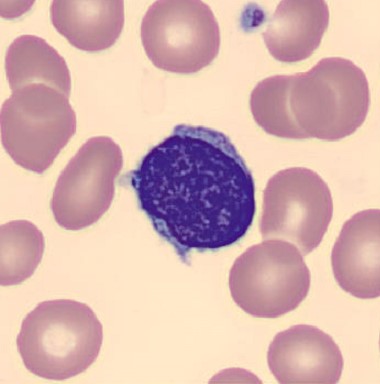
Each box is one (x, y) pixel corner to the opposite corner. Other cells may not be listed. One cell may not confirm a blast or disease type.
Microscope photo of a blood film.
Mantle cell lymphoma cell: (130, 122) to (257, 266)